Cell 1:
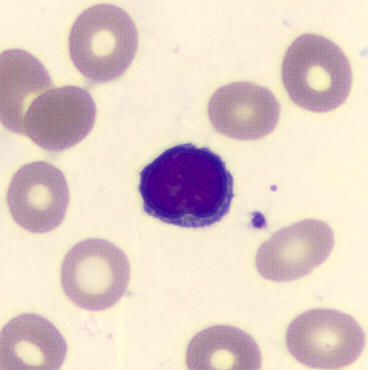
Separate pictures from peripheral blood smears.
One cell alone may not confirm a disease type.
Lymphocyte.
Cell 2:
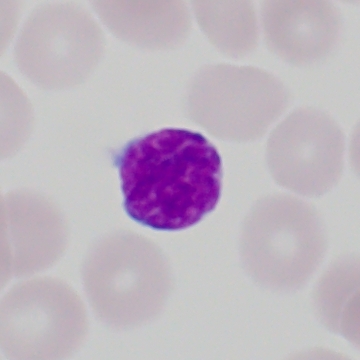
Follicular lymphoma cell.
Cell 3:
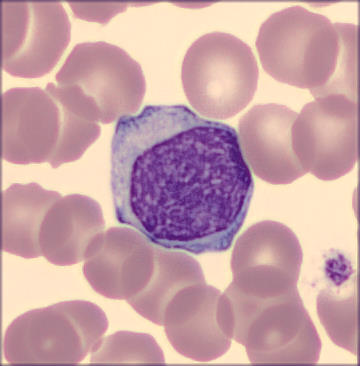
Hyperbasophilic/activated lymphocyte.
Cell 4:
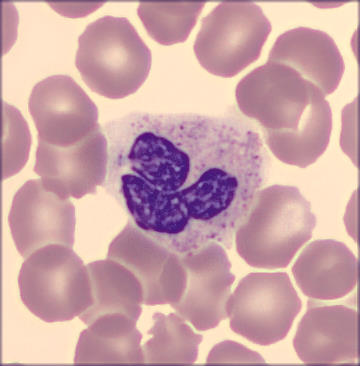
Neutrophil.
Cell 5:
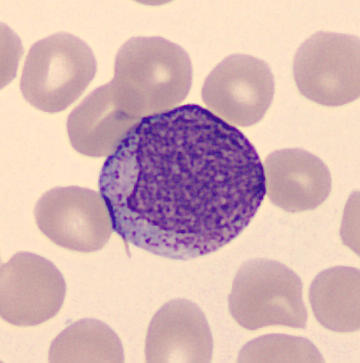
Monocyte.
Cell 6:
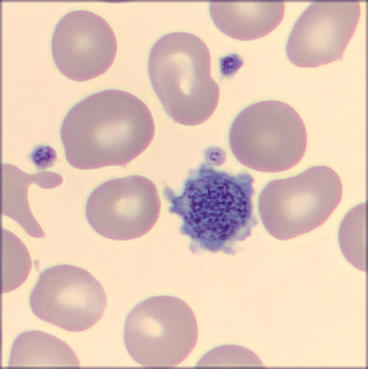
Giant platelet.
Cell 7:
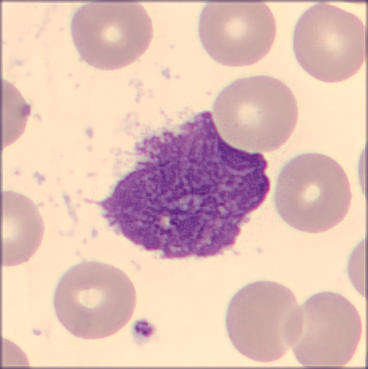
Lysed cell.
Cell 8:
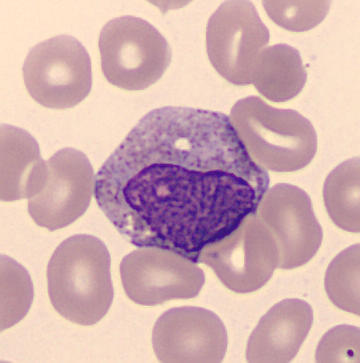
Myelocyte.